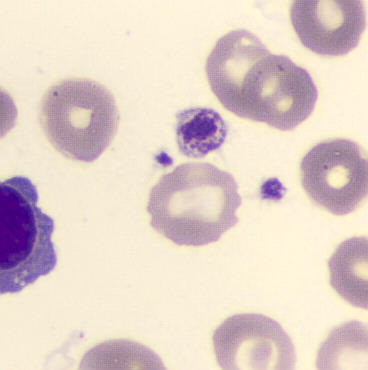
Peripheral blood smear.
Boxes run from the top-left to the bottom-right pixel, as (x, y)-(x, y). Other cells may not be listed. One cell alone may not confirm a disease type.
Giant platelet: (165, 89)-(224, 211)